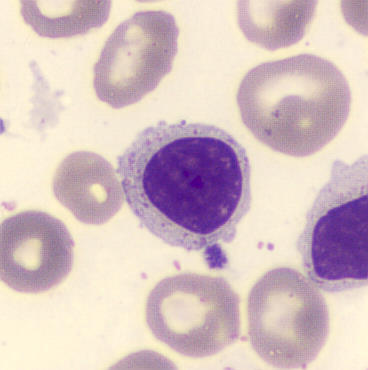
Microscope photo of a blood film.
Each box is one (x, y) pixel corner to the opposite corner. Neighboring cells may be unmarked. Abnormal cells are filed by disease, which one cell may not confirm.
Large granular lymphocyte: (118, 118) to (253, 251)